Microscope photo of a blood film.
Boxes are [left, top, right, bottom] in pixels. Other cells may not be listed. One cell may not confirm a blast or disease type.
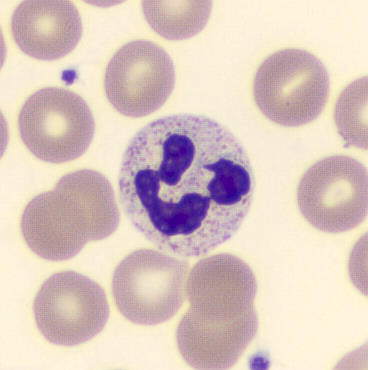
Neutrophil: [116, 111, 257, 260]